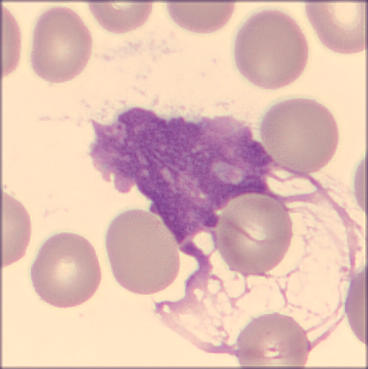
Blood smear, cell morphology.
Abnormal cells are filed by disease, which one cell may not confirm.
Classified as a lysed cell.